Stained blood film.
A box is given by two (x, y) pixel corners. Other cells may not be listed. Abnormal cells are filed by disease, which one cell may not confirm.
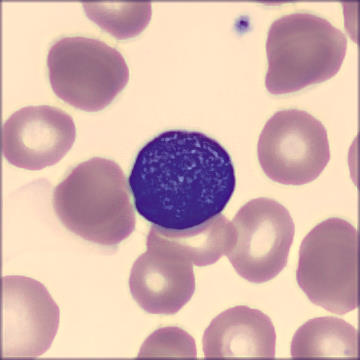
Undifferentiated blast: (127, 127)-(237, 234)